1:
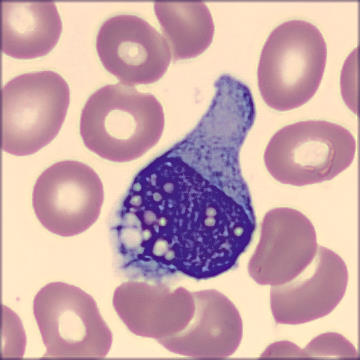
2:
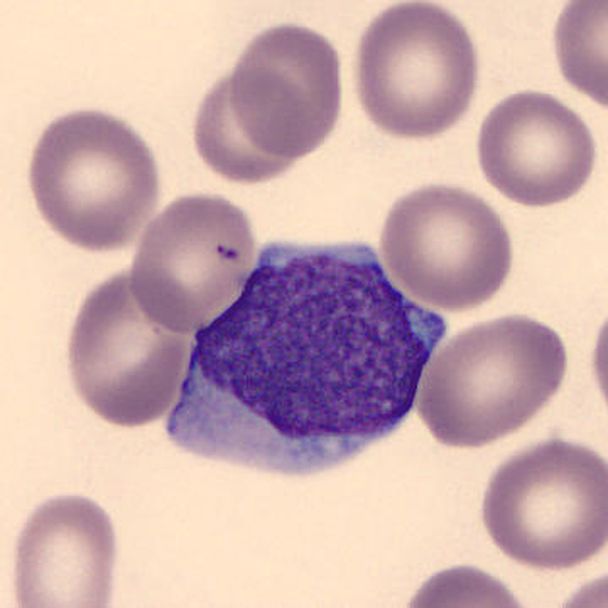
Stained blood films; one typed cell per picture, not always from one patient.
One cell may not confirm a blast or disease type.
1: monocyte
2: myeloblast